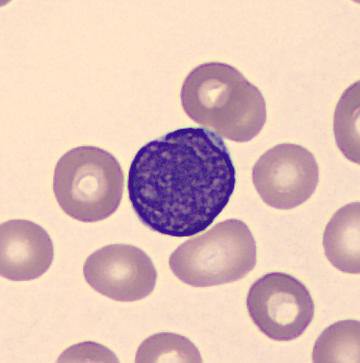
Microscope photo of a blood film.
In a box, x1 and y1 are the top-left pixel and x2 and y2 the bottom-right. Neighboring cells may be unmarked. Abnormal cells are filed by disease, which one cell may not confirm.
x1=125 y1=124 x2=237 y2=238: lymphoblast